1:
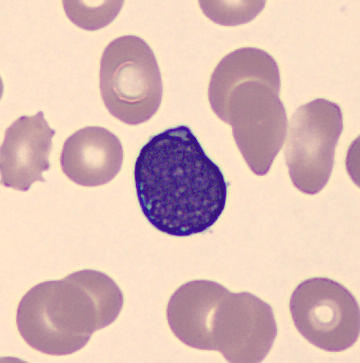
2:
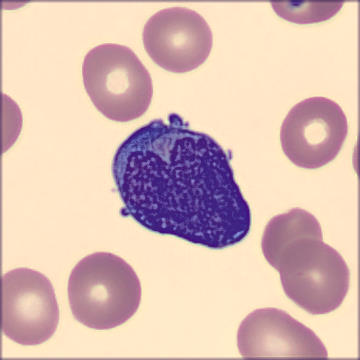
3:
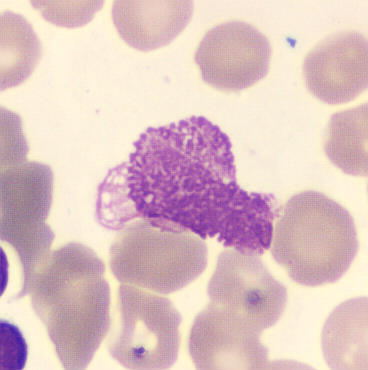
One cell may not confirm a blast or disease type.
Separate pictures from peripheral blood smears.
1: lymphoblast
2: acute promyelocytic leukemia (AML-M3) cell
3: lysed cell